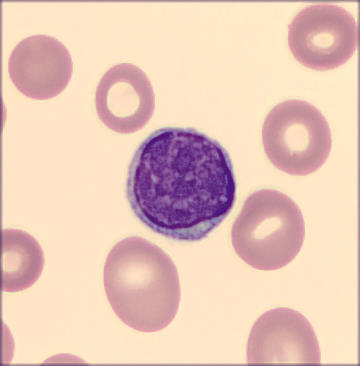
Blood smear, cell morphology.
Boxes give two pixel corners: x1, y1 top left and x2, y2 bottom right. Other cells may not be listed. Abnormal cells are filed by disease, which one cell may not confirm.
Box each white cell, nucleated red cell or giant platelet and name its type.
Chronic lymphocytic leukemia cell: x1=124 y1=124 x2=237 y2=242